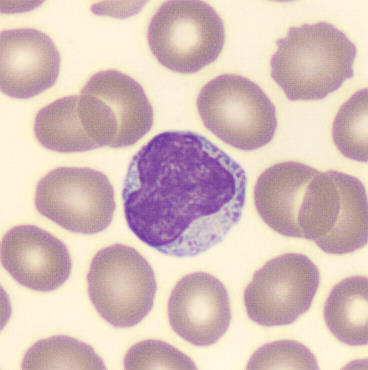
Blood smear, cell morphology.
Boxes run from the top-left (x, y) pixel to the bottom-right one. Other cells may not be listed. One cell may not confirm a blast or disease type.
Large granular lymphocyte: (120, 127) to (248, 260)